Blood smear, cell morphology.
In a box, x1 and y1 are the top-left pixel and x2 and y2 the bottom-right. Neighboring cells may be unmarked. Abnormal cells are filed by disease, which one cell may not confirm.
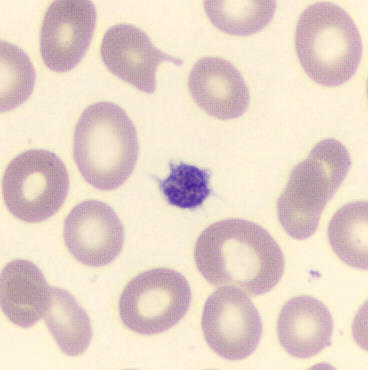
x1=158 y1=161 x2=213 y2=211: giant platelet